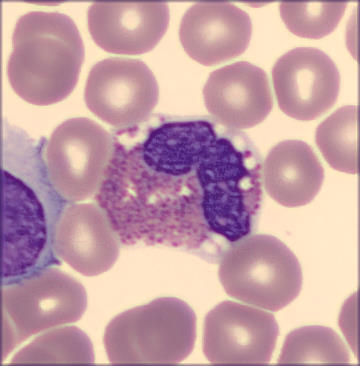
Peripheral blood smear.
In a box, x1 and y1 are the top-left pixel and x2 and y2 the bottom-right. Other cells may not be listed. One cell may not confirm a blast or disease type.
Eosinophil: x1=0 y1=120 x2=59 y2=284
Eosinophil: x1=93 y1=112 x2=264 y2=264